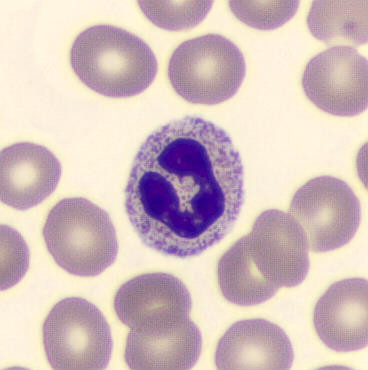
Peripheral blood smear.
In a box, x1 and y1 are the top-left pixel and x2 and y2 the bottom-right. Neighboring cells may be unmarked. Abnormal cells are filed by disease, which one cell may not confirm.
Neutrophil: x1=123 y1=114 x2=248 y2=261